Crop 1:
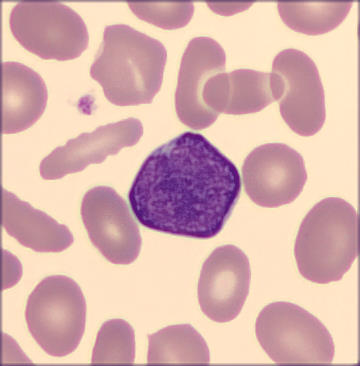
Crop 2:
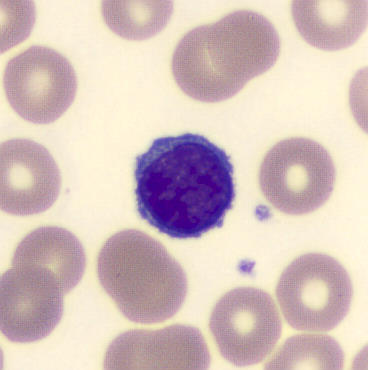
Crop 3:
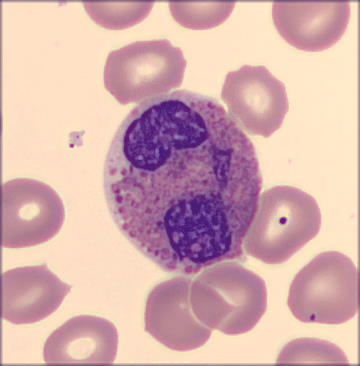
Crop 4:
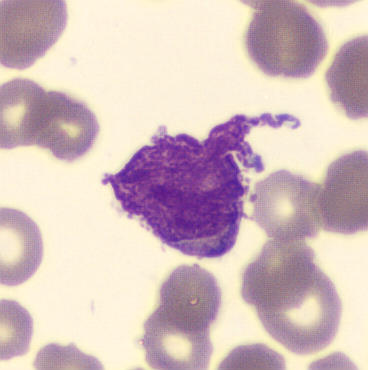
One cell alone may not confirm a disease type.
Stained blood films; one typed cell per picture, not always from one patient.
Crop 1: lymphoblast
Crop 2: lymphocyte
Crop 3: eosinophil
Crop 4: acute promyelocytic leukemia (AML-M3) cell